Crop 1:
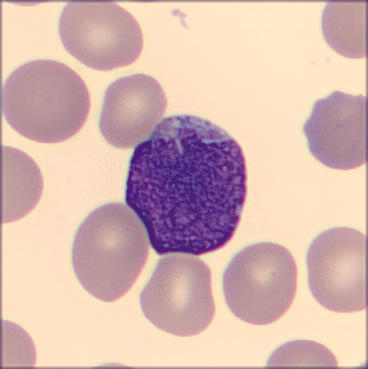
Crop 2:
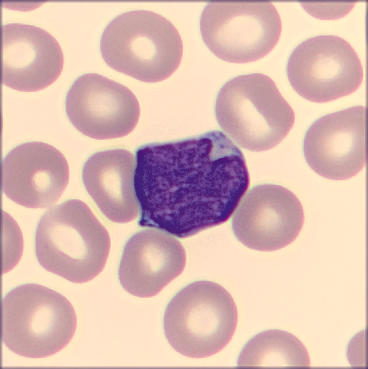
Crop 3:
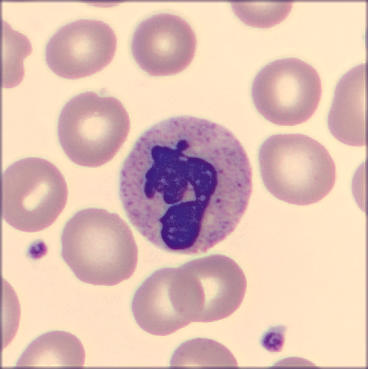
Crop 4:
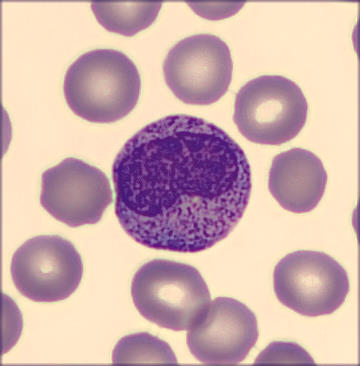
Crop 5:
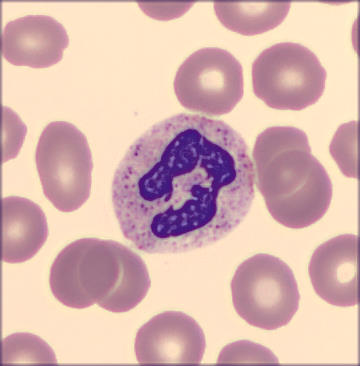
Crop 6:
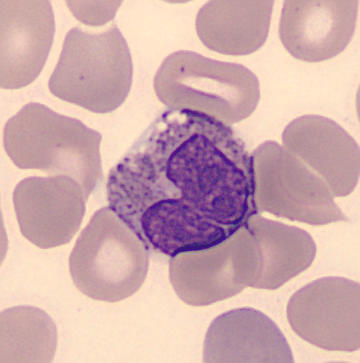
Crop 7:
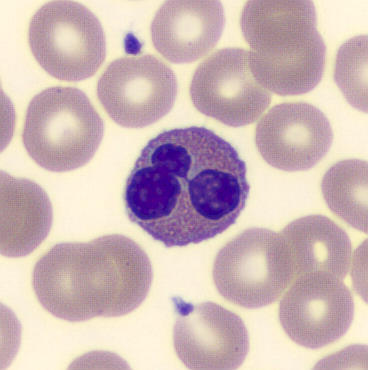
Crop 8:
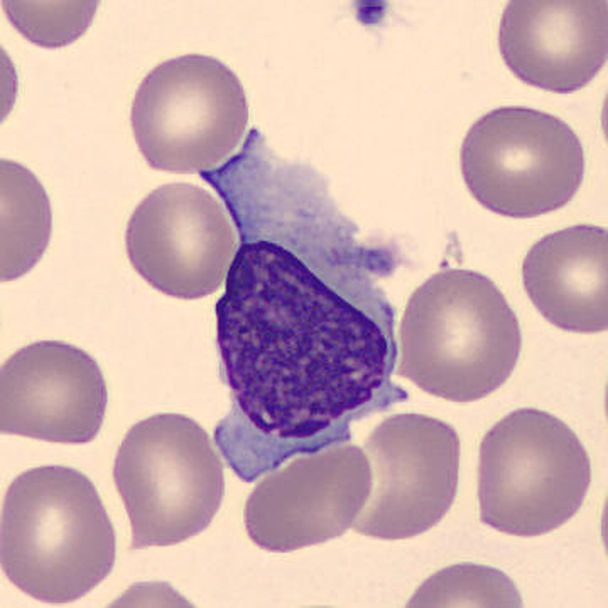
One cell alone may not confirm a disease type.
Cells from blood smears; they may come from different patients.
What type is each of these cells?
Crop 1: myeloblast
Crop 2: chronic lymphocytic leukemia cell
Crop 3: neutrophil
Crop 4: myelocyte
Crop 5: neutrophil
Crop 6: metamyelocyte
Crop 7: eosinophil
Crop 8: marginal zone lymphoma cell